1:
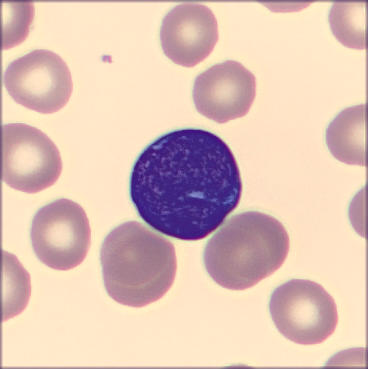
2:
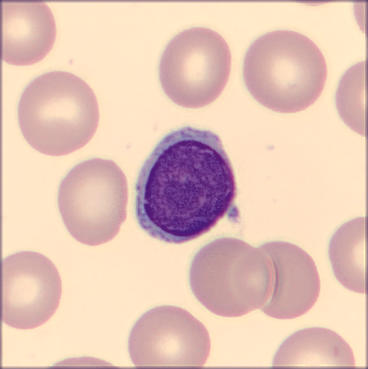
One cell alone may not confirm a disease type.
Stained blood films; one typed cell per picture, not always from one patient.
1: lymphoblast
2: lymphocyte